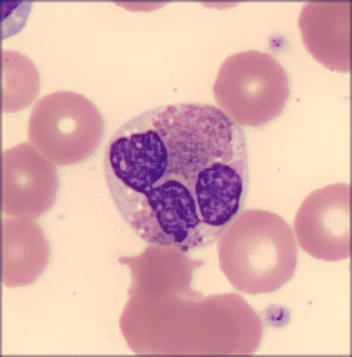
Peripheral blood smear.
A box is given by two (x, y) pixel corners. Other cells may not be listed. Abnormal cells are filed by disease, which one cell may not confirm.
Eosinophil: (0, 0)-(37, 44)
Eosinophil: (103, 100)-(250, 250)